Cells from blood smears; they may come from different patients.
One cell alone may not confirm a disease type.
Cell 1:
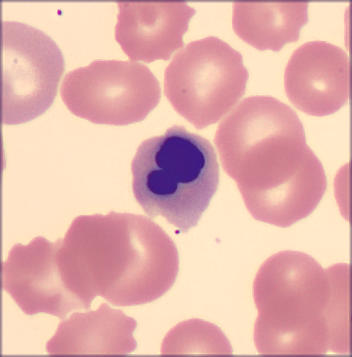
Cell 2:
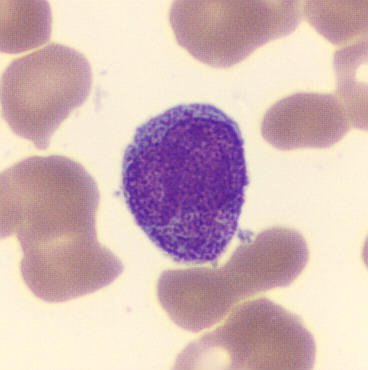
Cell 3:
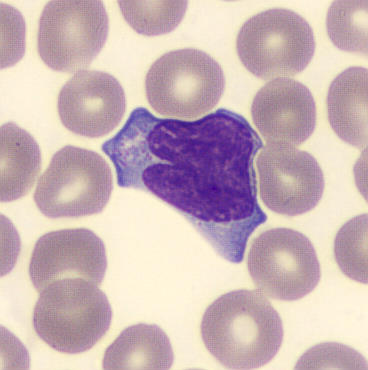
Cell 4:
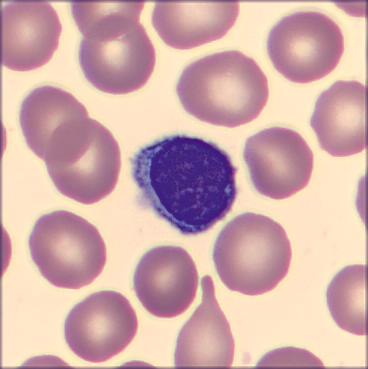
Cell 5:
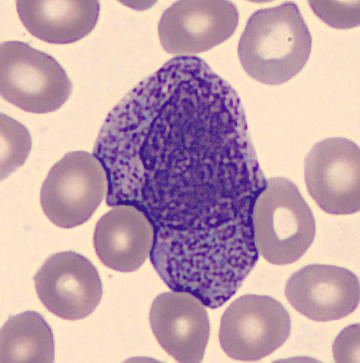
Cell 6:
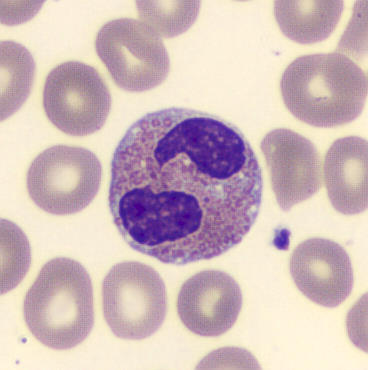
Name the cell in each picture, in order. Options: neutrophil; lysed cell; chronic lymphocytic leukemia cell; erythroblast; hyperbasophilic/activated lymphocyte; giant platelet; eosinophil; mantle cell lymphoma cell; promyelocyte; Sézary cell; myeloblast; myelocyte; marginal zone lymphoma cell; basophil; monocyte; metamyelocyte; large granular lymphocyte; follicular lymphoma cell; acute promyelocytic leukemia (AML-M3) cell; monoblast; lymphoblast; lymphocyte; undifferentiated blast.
Cell 1: erythroblast
Cell 2: acute promyelocytic leukemia (AML-M3) cell
Cell 3: hyperbasophilic/activated lymphocyte
Cell 4: lymphocyte
Cell 5: promyelocyte
Cell 6: eosinophil